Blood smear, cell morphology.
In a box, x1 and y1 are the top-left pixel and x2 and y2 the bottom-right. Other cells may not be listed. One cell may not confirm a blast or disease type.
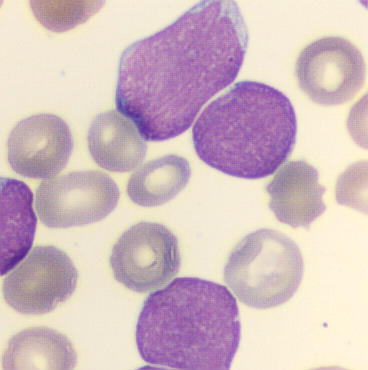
x1=113 y1=0 x2=250 y2=143: lymphoblast
x1=131 y1=272 x2=244 y2=369: lymphoblast
x1=185 y1=92 x2=294 y2=162: lymphoblast
3 cells are marked: lymphoblast (3).